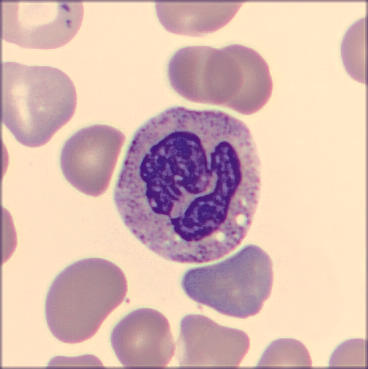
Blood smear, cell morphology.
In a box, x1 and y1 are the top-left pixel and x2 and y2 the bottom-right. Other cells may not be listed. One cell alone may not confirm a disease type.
x1=113 y1=105 x2=262 y2=266: neutrophil